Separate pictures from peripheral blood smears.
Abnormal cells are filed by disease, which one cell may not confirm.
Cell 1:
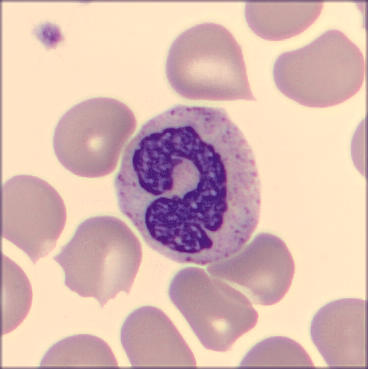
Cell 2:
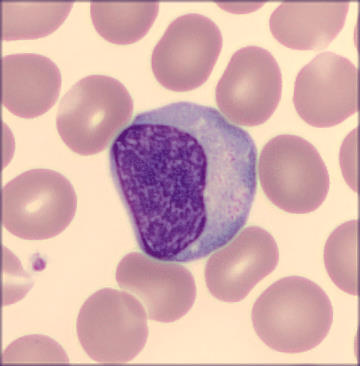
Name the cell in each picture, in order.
Cell 1: neutrophil
Cell 2: hyperbasophilic/activated lymphocyte